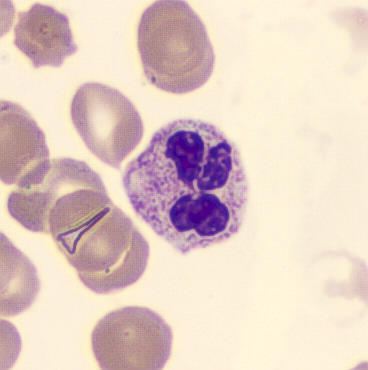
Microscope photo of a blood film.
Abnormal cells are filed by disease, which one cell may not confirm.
Classified as a neutrophil.